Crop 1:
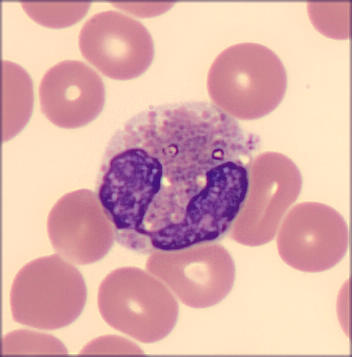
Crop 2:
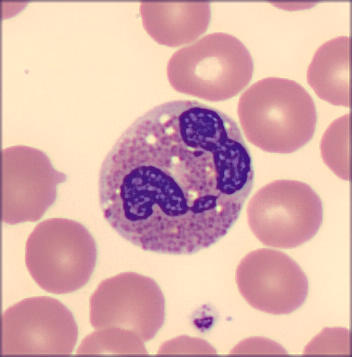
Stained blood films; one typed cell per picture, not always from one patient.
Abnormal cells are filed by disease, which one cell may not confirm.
Crop 1: eosinophil
Crop 2: eosinophil